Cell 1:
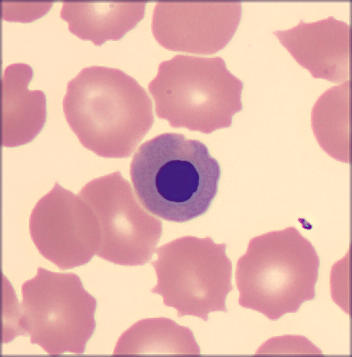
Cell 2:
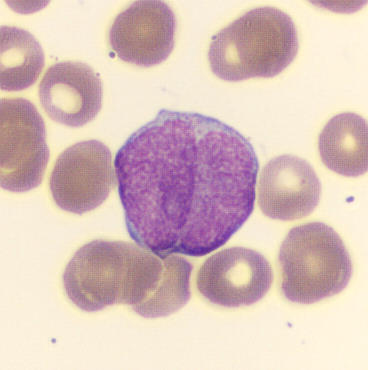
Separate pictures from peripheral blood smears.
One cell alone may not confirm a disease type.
Cell 1: erythroblast
Cell 2: acute promyelocytic leukemia (AML-M3) cell